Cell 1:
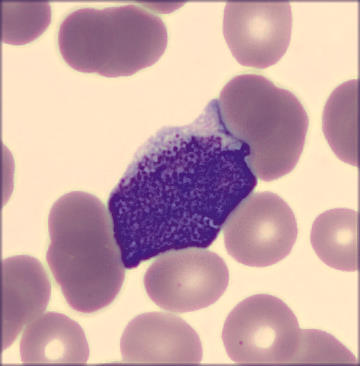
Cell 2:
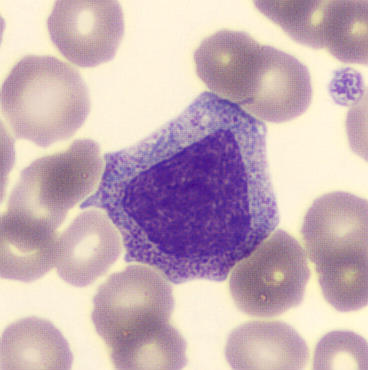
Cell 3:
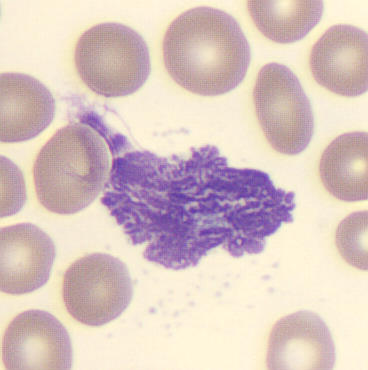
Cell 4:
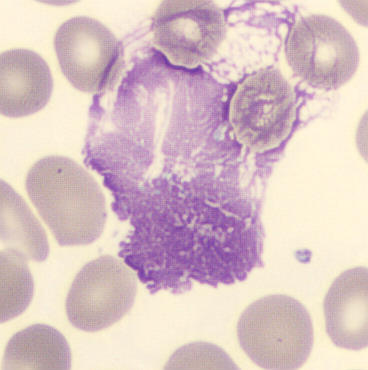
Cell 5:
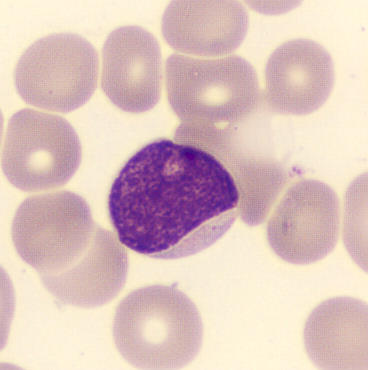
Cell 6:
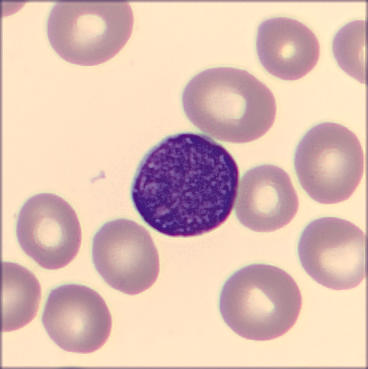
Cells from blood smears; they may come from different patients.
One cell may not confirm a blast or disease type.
Cell 1: acute promyelocytic leukemia (AML-M3) cell
Cell 2: promyelocyte
Cell 3: lysed cell
Cell 4: lysed cell
Cell 5: myeloblast
Cell 6: lymphoblast